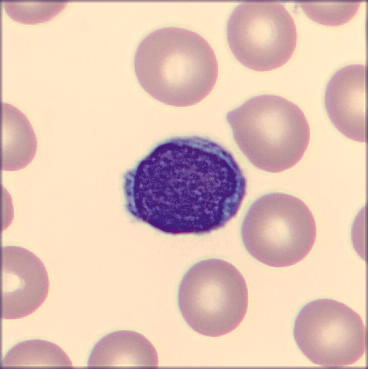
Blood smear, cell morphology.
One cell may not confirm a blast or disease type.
Lymphocyte.